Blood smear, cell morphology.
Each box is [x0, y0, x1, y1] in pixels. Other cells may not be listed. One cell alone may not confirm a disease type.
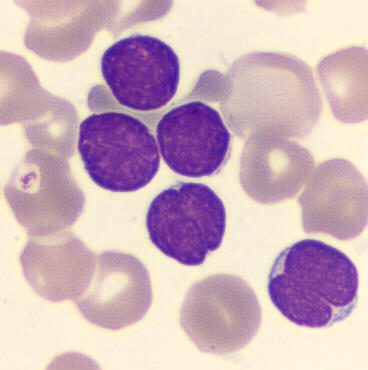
5 cells are marked: follicular lymphoma cell (5).
[78, 111, 160, 192]: follicular lymphoma cell
[98, 33, 182, 110]: follicular lymphoma cell
[143, 180, 229, 266]: follicular lymphoma cell
[158, 87, 231, 179]: follicular lymphoma cell
[265, 237, 360, 329]: follicular lymphoma cell